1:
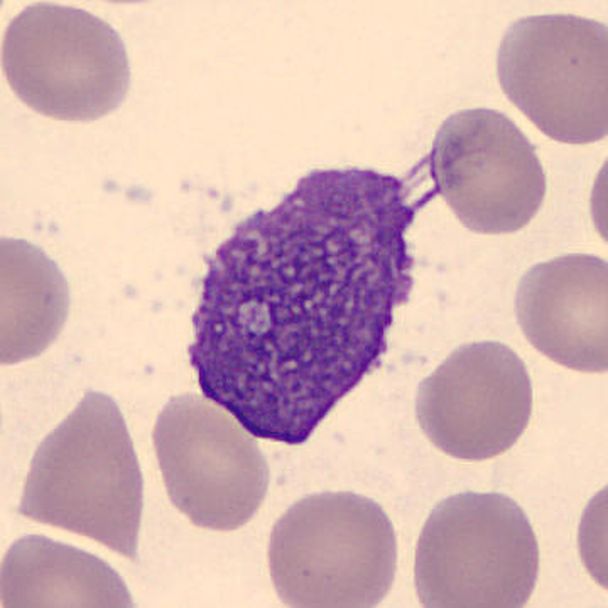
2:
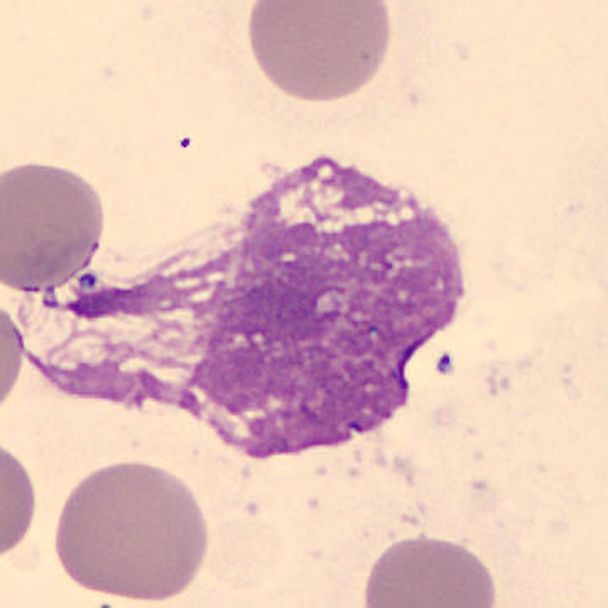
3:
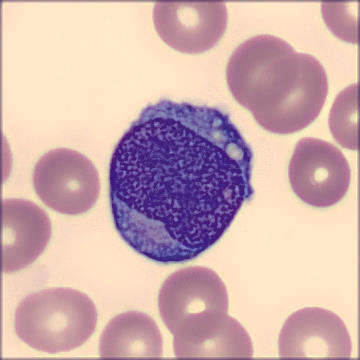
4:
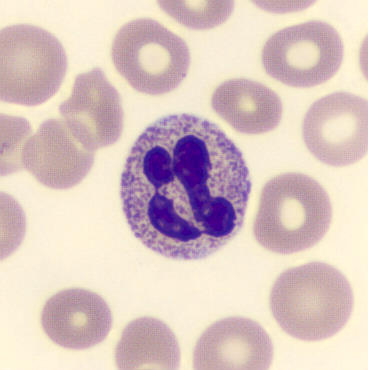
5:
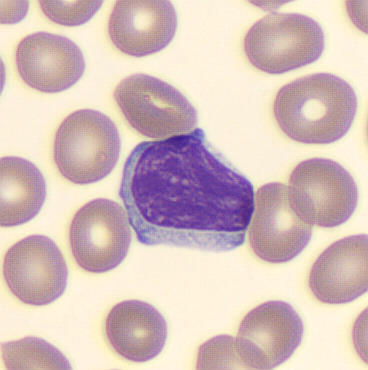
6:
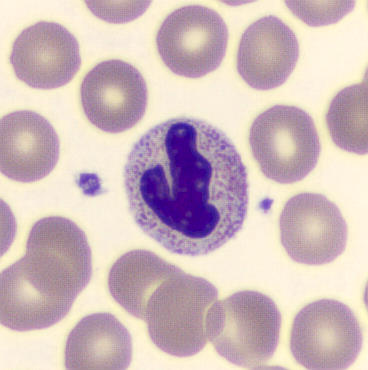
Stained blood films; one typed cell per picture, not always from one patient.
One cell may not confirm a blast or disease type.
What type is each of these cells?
1: lysed cell
2: lysed cell
3: acute promyelocytic leukemia (AML-M3) cell
4: neutrophil
5: chronic lymphocytic leukemia cell
6: neutrophil